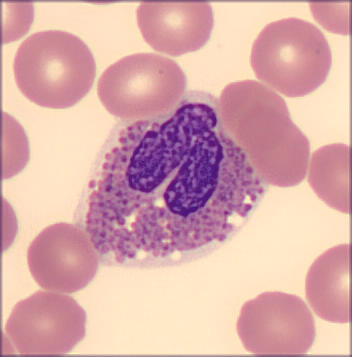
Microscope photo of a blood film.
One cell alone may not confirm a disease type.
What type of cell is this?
Eosinophil.